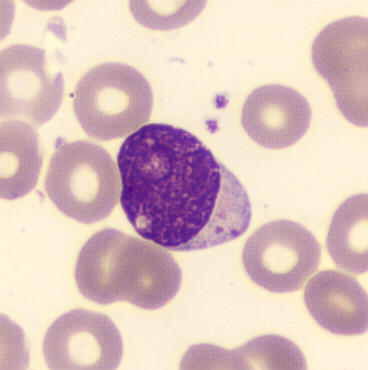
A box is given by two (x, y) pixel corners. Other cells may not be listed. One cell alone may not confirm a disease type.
Blood smear, cell morphology.
(113, 121)-(251, 254): myeloblast